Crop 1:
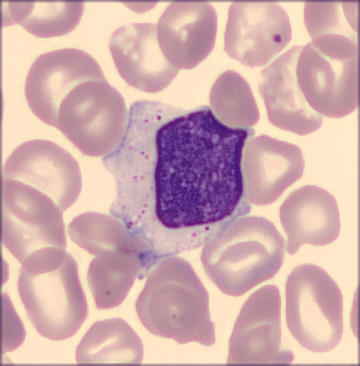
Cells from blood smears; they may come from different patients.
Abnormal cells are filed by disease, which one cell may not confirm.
Large granular lymphocyte.
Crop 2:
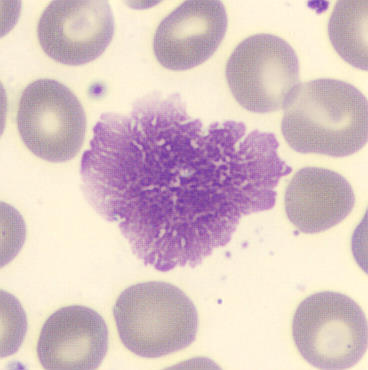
Lysed cell.
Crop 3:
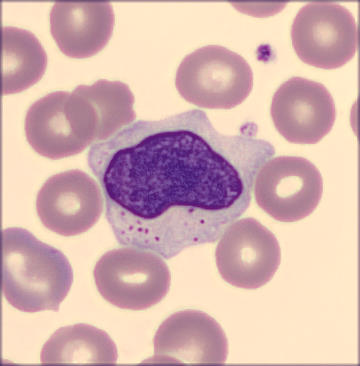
Large granular lymphocyte.
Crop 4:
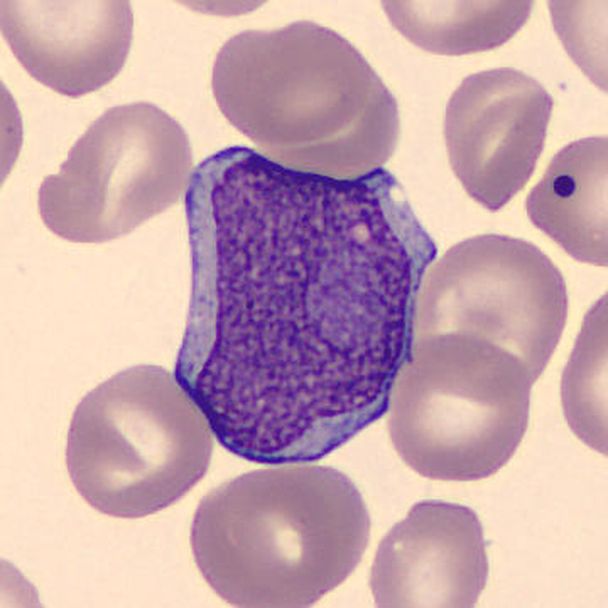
Myeloblast.
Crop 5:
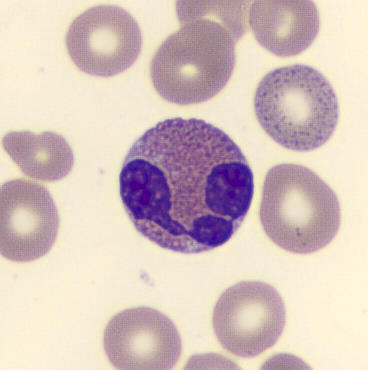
Eosinophil.
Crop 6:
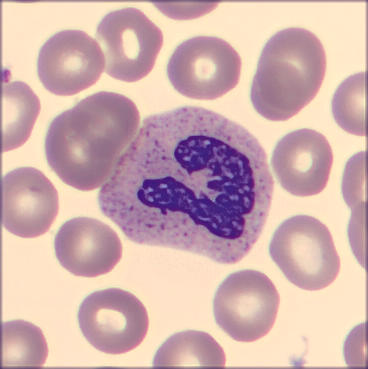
Neutrophil.